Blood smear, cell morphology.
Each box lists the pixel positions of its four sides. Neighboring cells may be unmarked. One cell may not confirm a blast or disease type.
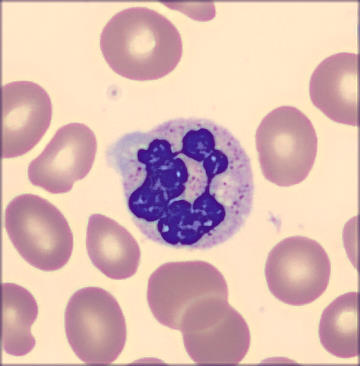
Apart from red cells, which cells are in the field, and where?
Neutrophil: left=111, top=115, right=255, bottom=252